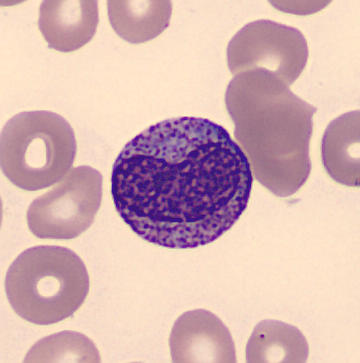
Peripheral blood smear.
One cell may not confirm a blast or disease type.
The cell is a metamyelocyte.